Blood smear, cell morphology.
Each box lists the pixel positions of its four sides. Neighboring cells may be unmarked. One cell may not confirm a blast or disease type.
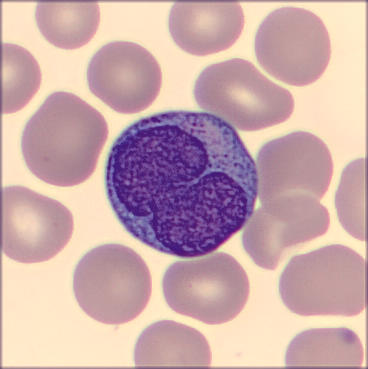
Myeloblast: left=104, top=106, right=260, bottom=258